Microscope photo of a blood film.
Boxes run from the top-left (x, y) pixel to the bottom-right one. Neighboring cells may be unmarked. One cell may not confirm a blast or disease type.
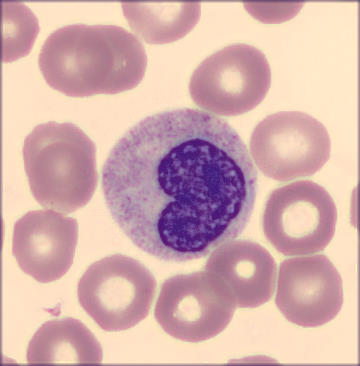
(99, 107) to (256, 264): neutrophil